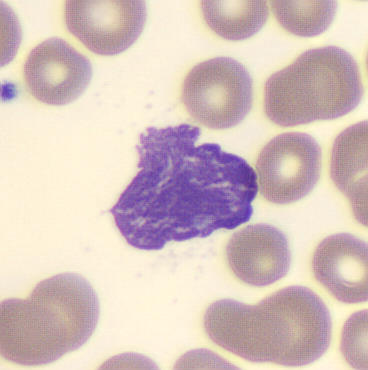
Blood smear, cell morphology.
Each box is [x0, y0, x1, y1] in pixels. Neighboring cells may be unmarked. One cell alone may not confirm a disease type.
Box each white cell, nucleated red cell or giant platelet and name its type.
Lysed cell: [108, 120, 260, 252]